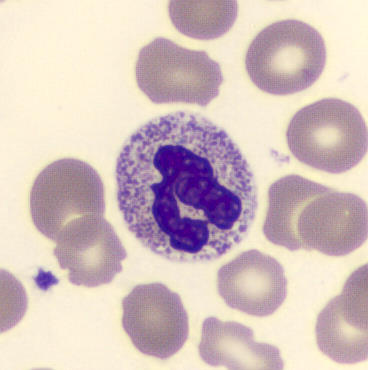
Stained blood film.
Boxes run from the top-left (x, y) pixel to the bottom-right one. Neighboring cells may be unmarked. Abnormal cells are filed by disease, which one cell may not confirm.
Neutrophil: (113, 108) to (259, 266)